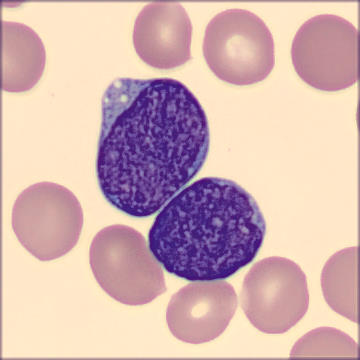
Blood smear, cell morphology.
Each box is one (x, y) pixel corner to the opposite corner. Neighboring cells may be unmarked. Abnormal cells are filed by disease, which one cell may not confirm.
(94, 76) to (212, 218): undifferentiated blast
(149, 174) to (266, 281): undifferentiated blast